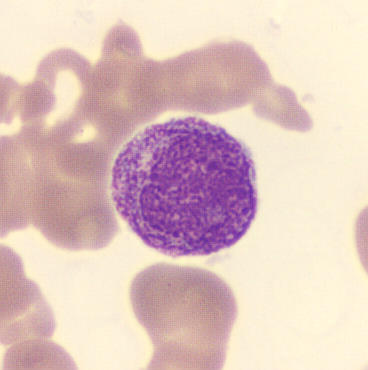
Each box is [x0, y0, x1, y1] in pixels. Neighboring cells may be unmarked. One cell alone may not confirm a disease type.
Stained blood film.
Acute promyelocytic leukemia (AML-M3) cell: [109, 115, 262, 262]